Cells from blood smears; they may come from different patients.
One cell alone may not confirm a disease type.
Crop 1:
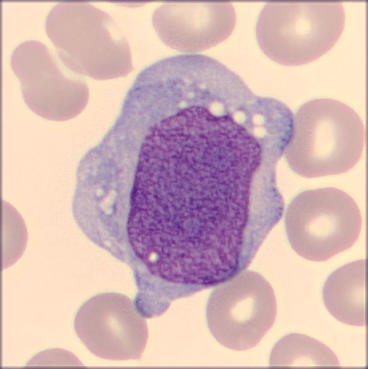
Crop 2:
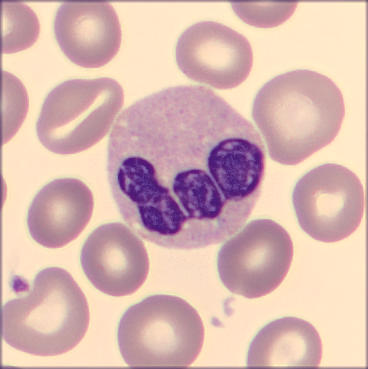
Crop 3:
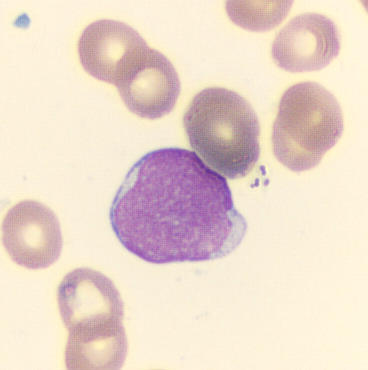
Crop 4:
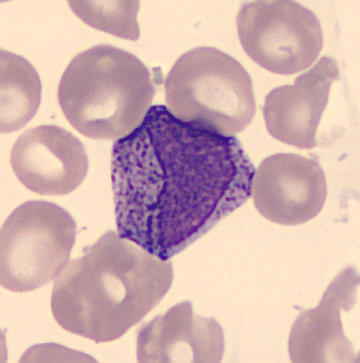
Crop 1: monoblast
Crop 2: neutrophil
Crop 3: lymphoblast
Crop 4: metamyelocyte